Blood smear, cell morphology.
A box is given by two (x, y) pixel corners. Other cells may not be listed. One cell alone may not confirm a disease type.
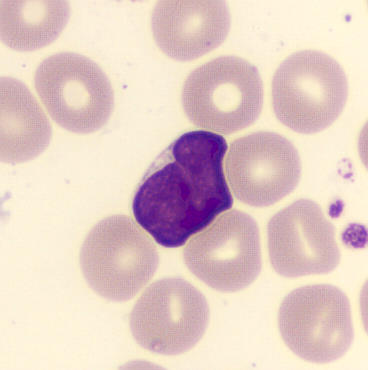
Follicular lymphoma cell: (131, 127)-(233, 249)